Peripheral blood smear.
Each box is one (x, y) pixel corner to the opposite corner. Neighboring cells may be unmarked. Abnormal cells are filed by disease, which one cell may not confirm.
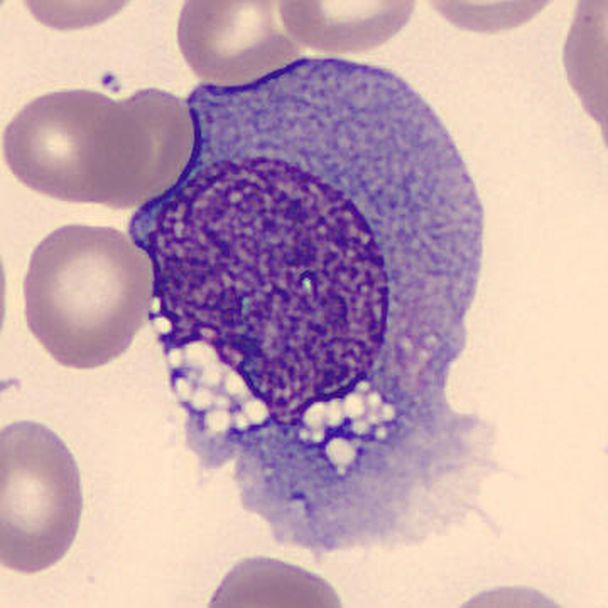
(135, 47) to (484, 554): monoblast